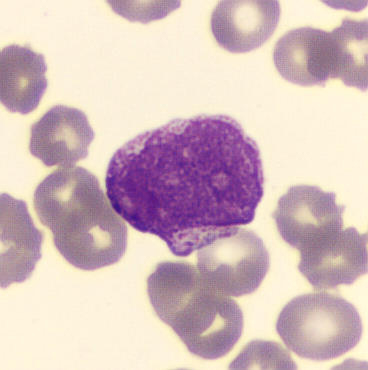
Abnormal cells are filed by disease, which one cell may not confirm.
Stained blood film.
This is an acute promyelocytic leukemia (AML-M3) cell.